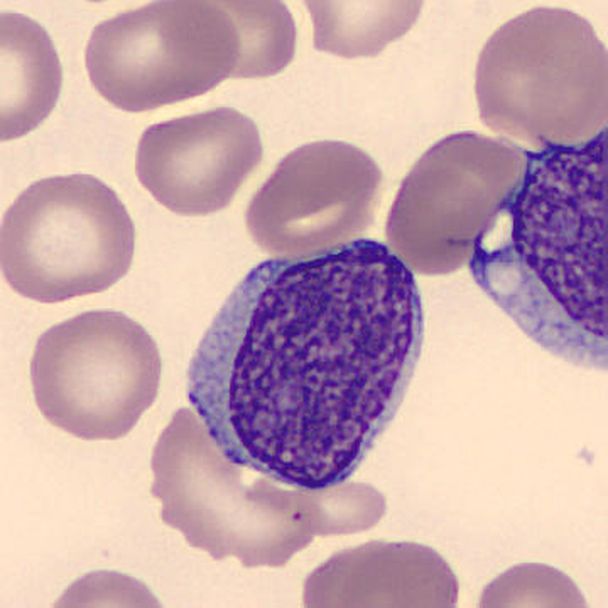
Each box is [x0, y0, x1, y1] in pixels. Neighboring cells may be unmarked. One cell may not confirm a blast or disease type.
Stained blood film.
Myeloblast: [185, 237, 428, 492]